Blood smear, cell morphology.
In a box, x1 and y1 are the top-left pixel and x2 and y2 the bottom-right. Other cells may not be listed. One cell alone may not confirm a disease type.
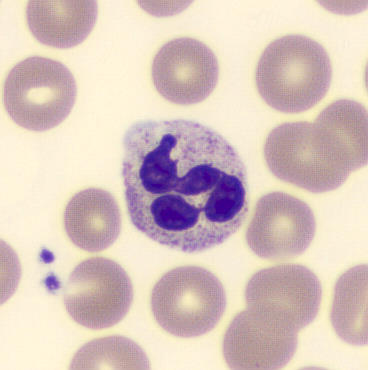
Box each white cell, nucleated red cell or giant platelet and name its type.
Neutrophil: x1=120 y1=116 x2=252 y2=255